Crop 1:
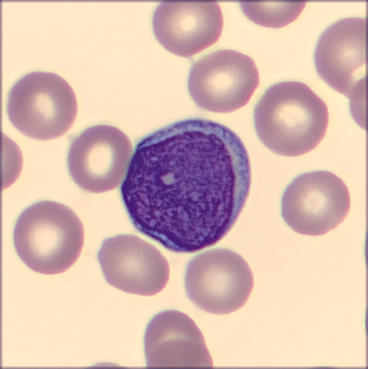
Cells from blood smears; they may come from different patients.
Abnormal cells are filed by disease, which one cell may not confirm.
Monoblast.
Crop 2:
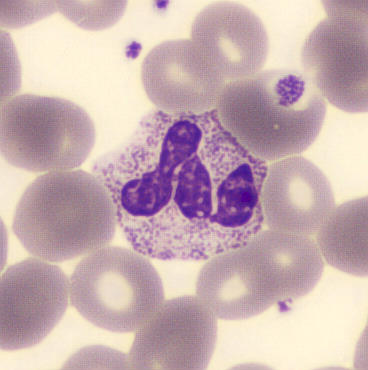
Neutrophil.
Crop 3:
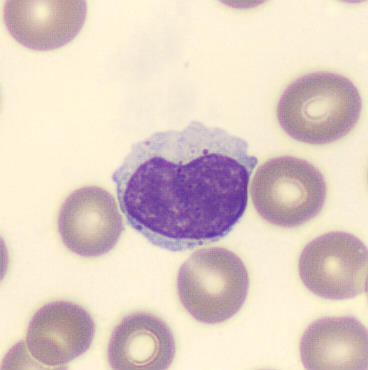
Large granular lymphocyte.
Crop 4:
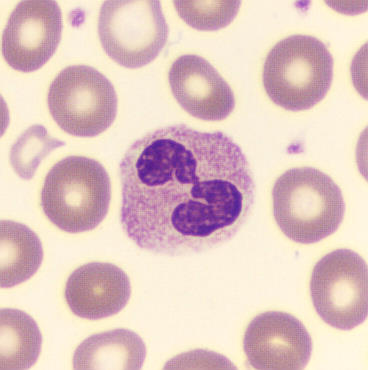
Neutrophil.